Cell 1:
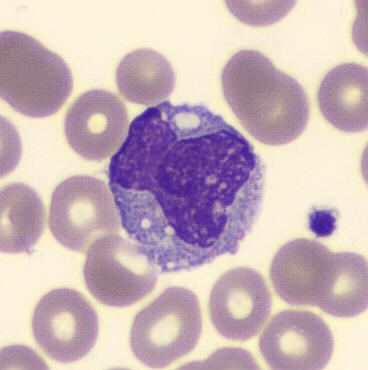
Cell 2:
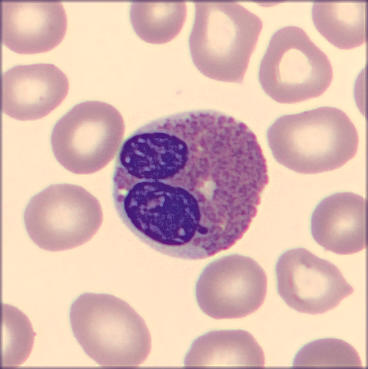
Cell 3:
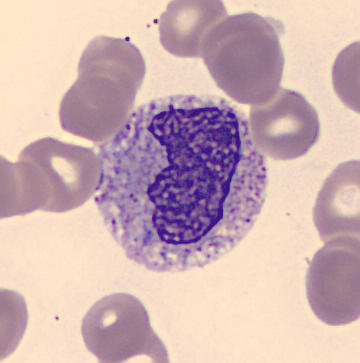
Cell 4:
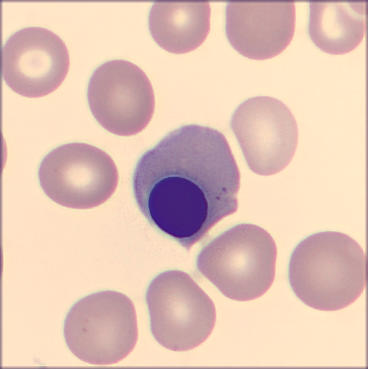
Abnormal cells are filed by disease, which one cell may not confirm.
Stained blood films; one typed cell per picture, not always from one patient.
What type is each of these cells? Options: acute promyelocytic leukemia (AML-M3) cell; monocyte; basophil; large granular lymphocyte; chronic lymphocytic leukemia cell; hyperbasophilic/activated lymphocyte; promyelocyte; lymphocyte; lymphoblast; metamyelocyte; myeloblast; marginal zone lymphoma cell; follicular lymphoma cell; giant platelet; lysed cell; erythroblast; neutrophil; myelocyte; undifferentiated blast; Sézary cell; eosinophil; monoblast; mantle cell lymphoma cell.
Cell 1: monocyte
Cell 2: eosinophil
Cell 3: metamyelocyte
Cell 4: erythroblast